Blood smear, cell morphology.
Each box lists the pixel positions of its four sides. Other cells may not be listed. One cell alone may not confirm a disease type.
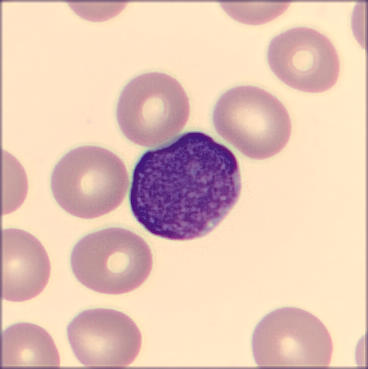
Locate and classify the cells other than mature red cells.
Lymphoblast: left=128, top=129, right=242, bottom=241